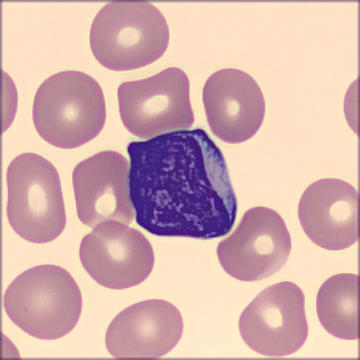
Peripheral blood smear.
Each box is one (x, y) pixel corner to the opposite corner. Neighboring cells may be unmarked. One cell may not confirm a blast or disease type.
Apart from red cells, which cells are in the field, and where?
Chronic lymphocytic leukemia cell: (126, 127) to (238, 240)